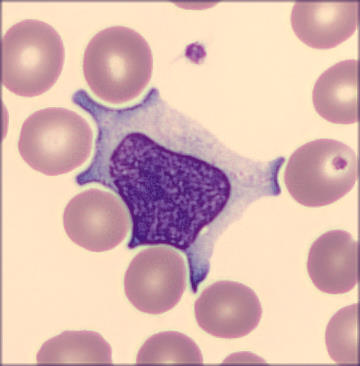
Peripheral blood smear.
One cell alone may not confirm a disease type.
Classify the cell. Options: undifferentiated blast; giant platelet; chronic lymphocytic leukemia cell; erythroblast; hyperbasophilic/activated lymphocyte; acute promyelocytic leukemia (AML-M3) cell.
This is a hyperbasophilic/activated lymphocyte.